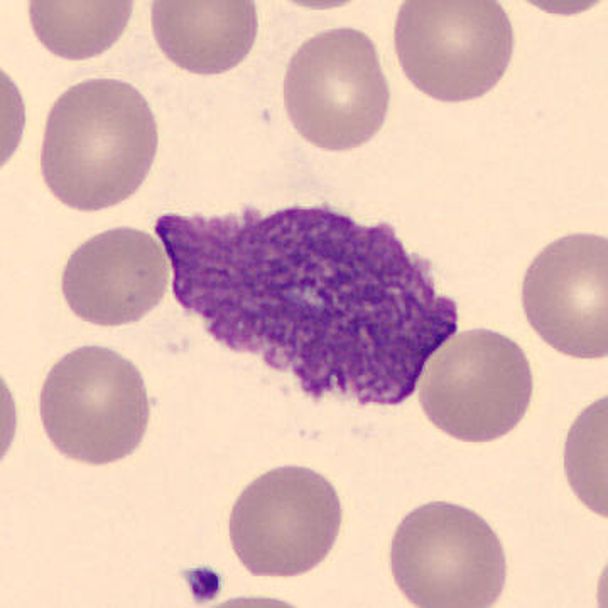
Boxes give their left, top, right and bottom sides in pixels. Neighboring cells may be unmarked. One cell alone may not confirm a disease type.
Peripheral blood smear.
Lysed cell: left=158, top=198, right=460, bottom=409